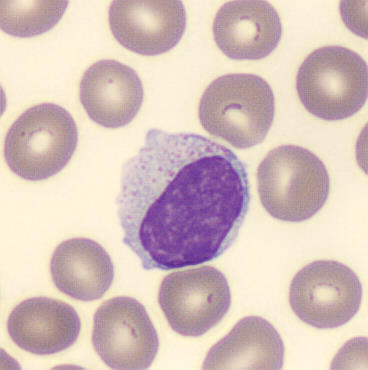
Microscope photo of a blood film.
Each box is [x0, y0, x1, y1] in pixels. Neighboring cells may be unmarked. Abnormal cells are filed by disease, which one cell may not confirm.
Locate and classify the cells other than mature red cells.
Large granular lymphocyte: [114, 126, 254, 272]